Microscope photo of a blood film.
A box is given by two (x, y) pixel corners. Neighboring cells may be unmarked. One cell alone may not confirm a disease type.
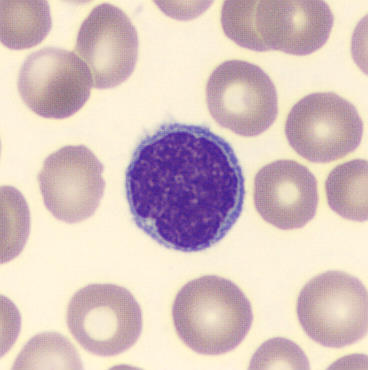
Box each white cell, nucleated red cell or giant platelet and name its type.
Marginal zone lymphoma cell: (123, 119)-(248, 255)